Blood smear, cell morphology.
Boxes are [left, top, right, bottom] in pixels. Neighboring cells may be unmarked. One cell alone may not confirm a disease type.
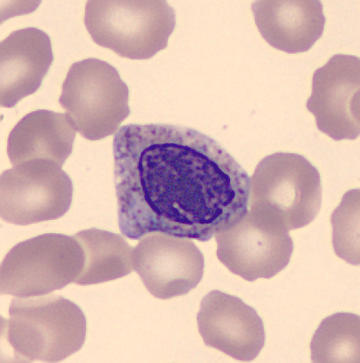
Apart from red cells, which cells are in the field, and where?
Myelocyte: [110, 120, 249, 244]